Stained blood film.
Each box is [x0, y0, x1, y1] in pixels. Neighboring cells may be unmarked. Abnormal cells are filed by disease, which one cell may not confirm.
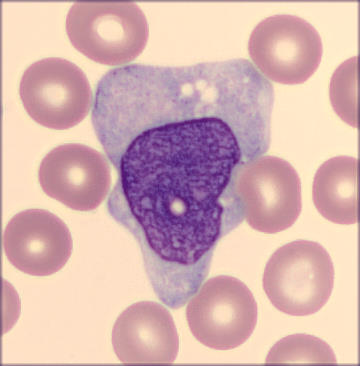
Monocyte: [95, 59, 268, 308]